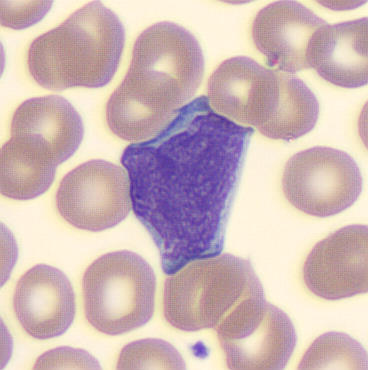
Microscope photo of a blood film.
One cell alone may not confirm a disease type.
Mantle cell lymphoma cell.